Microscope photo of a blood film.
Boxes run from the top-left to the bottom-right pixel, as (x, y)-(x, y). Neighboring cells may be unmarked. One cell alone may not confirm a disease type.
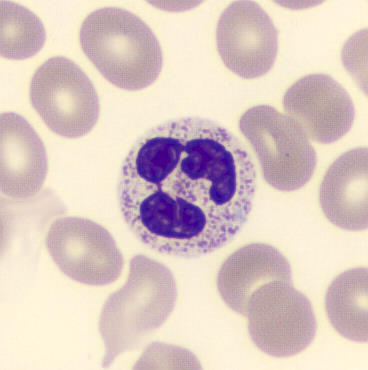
(117, 114)-(259, 262): neutrophil